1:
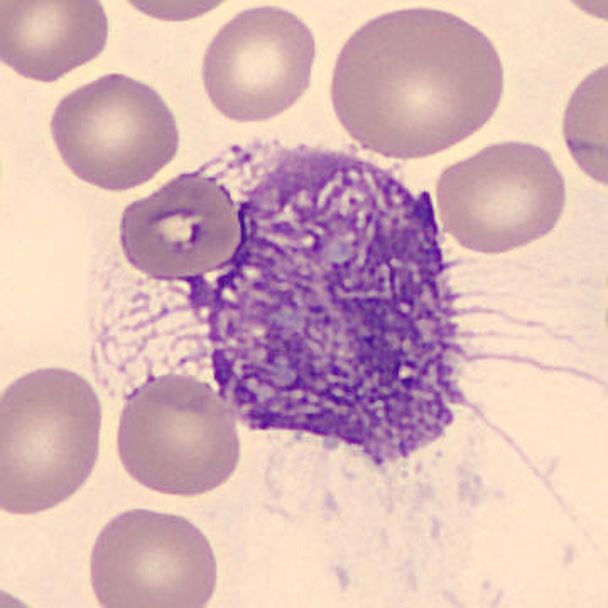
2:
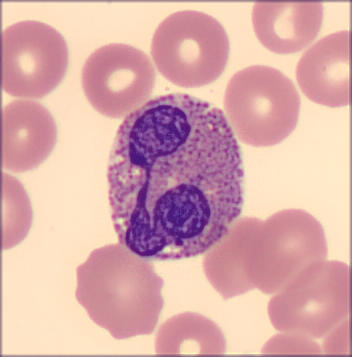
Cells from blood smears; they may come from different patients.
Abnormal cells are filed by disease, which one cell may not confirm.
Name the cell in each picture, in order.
1: lysed cell
2: eosinophil